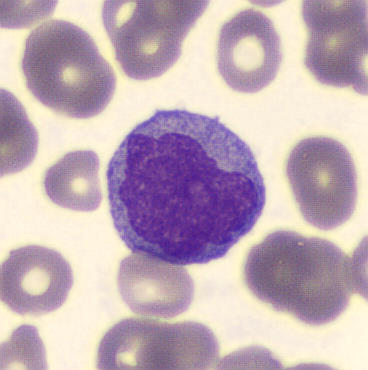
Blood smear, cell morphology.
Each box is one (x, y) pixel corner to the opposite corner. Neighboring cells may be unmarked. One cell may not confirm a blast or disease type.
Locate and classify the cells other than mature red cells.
Monoblast: (102, 105) to (268, 266)